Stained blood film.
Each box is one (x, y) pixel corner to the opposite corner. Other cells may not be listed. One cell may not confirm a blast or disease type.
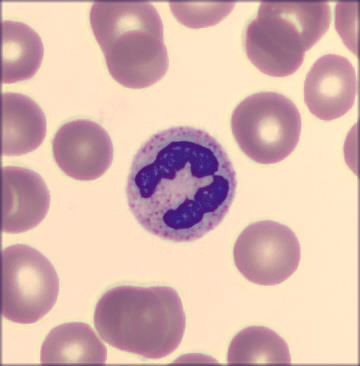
(125, 123) to (237, 243): neutrophil